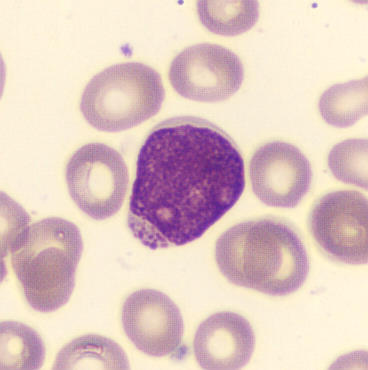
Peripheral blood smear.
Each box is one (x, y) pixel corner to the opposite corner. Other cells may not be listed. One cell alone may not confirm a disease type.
(126, 113) to (246, 252): lymphoblast